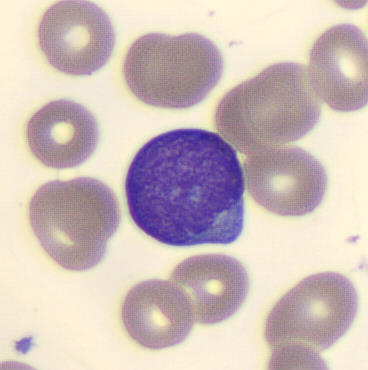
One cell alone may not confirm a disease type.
Blood smear, cell morphology.
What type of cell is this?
Myeloblast.